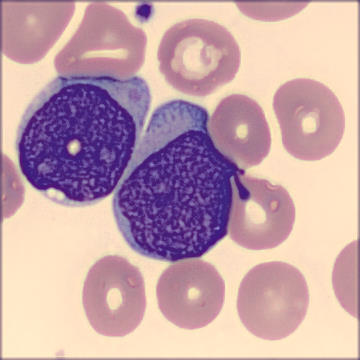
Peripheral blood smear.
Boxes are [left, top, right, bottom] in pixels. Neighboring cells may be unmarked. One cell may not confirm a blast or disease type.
Undifferentiated blast: [15, 66, 150, 207]
Undifferentiated blast: [111, 98, 236, 264]